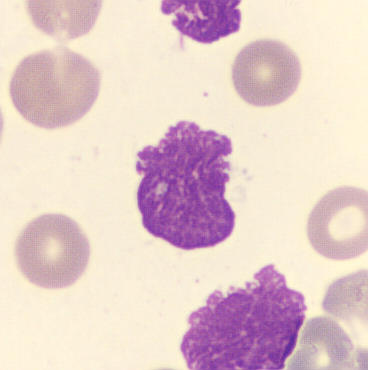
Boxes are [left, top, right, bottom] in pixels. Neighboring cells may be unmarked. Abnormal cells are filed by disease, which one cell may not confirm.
Microscope photo of a blood film.
Lysed cell: [132, 118, 238, 252]